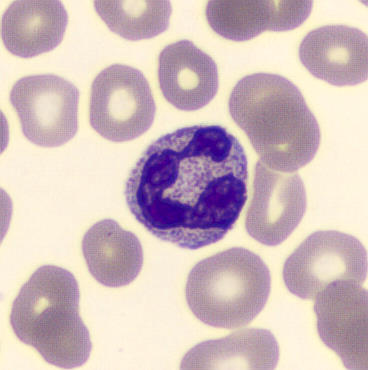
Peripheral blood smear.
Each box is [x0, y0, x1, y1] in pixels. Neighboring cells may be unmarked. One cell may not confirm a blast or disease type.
Neutrophil: [123, 121, 251, 251]